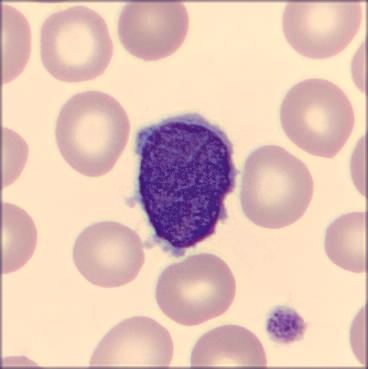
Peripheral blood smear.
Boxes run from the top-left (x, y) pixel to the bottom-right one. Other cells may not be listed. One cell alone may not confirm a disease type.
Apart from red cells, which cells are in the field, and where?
Sézary cell: (132, 109) to (235, 257)